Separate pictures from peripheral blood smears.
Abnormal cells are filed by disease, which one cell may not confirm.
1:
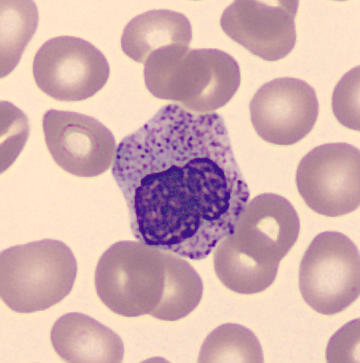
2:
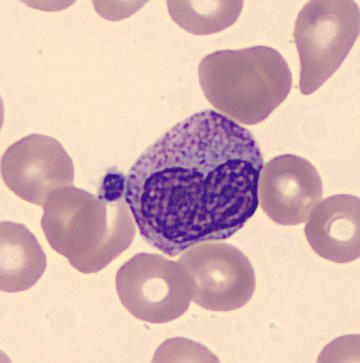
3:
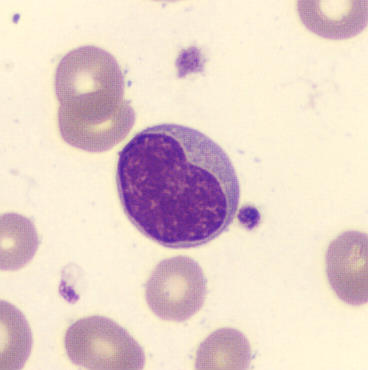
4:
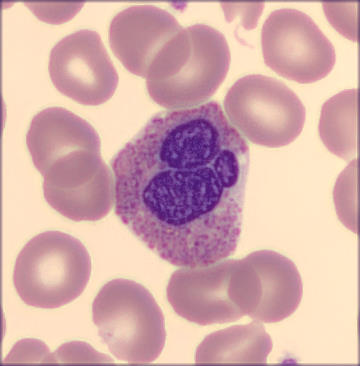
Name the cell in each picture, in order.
1: metamyelocyte
2: metamyelocyte
3: lymphocyte
4: eosinophil